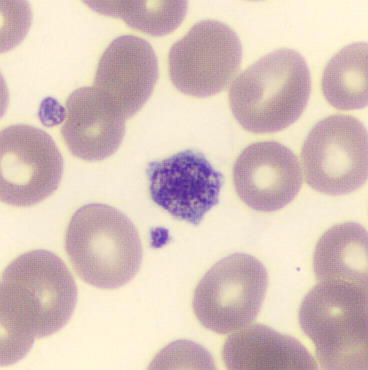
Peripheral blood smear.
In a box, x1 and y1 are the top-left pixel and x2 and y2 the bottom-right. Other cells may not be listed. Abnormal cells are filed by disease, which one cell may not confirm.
Giant platelet: x1=144 y1=148 x2=225 y2=224